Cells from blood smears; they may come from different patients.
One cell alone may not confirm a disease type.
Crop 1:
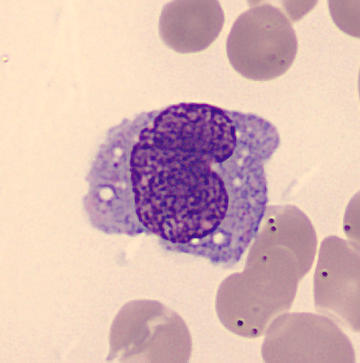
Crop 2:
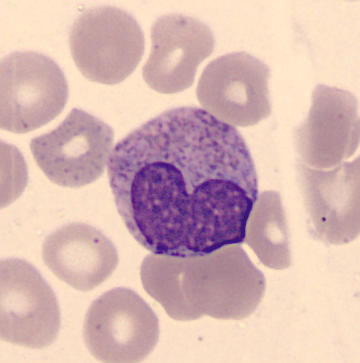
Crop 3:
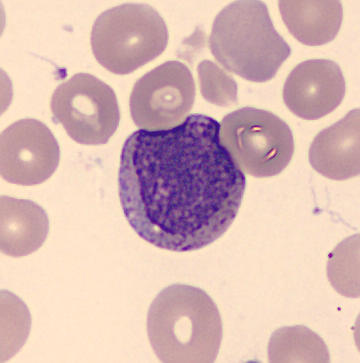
Crop 1: monoblast
Crop 2: metamyelocyte
Crop 3: myelocyte